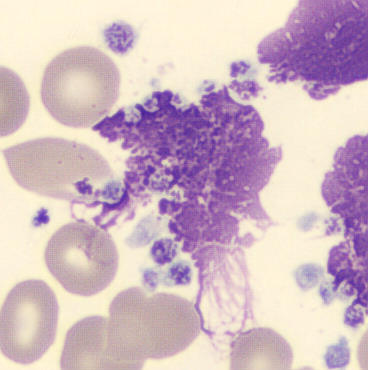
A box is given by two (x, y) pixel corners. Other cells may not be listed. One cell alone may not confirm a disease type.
Stained blood film.
(94, 79)-(275, 343): lysed cell
(246, 0)-(368, 90): lysed cell